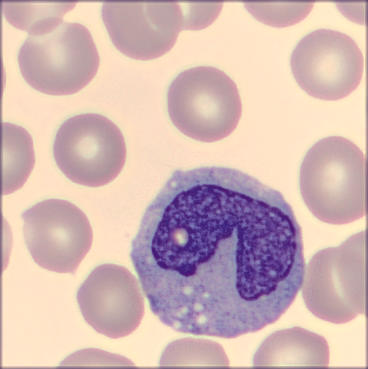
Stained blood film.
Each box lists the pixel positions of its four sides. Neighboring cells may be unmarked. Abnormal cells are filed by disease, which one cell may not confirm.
left=127, top=162, right=307, bottom=339: monocyte